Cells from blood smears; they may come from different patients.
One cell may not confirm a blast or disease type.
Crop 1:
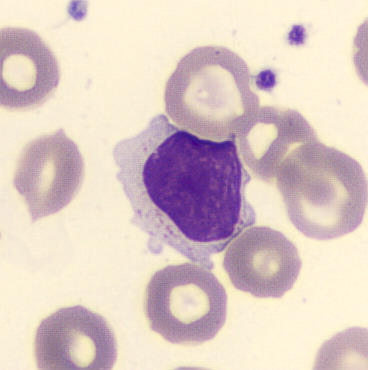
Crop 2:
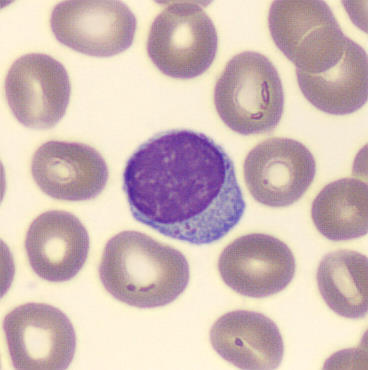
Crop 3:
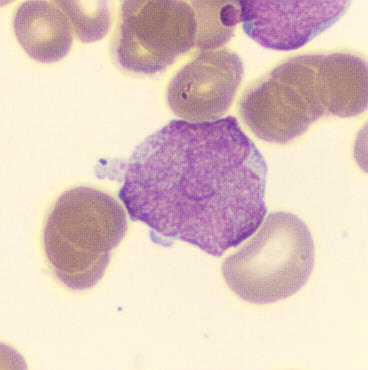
Crop 1: large granular lymphocyte
Crop 2: large granular lymphocyte
Crop 3: acute promyelocytic leukemia (AML-M3) cell